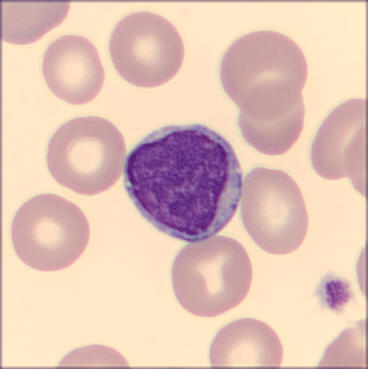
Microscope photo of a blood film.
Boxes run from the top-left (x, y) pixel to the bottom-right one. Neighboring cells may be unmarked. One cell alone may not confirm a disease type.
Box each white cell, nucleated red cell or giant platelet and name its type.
Lymphocyte: (124, 121) to (242, 243)